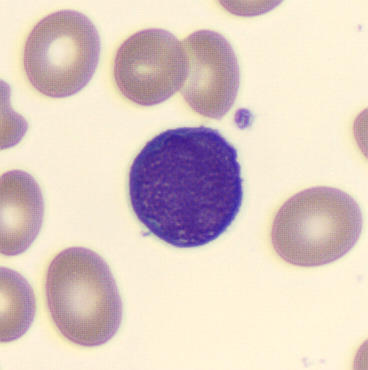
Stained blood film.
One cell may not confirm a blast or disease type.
The cell is a lymphoblast.